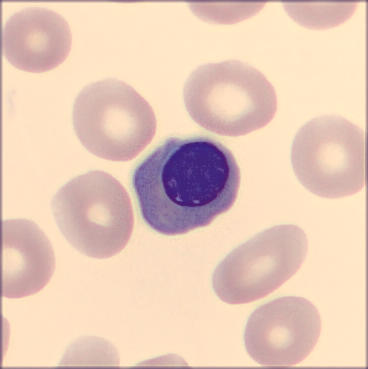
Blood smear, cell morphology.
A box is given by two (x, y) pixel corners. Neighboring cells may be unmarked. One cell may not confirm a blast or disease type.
(131, 133)-(240, 236): erythroblast